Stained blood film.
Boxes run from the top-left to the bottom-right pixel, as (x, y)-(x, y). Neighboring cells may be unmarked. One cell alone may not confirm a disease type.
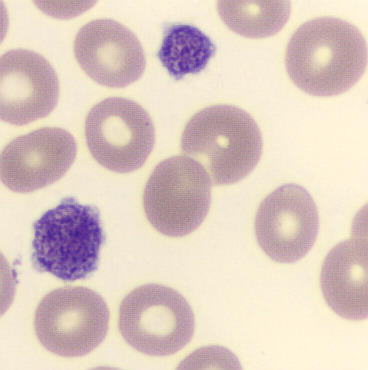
(28, 196)-(107, 281): giant platelet